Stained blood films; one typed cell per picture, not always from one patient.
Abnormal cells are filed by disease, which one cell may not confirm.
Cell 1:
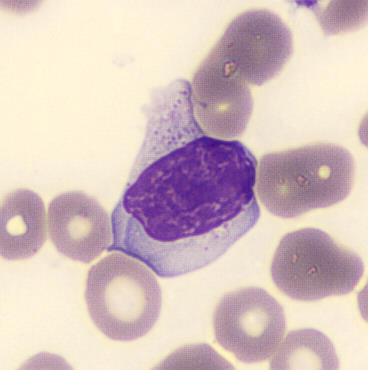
Large granular lymphocyte.
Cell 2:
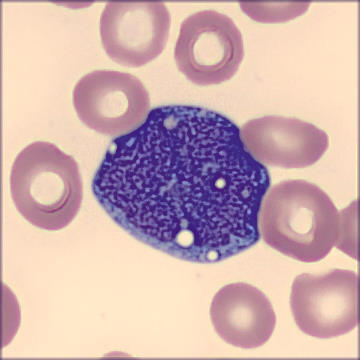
Undifferentiated blast.